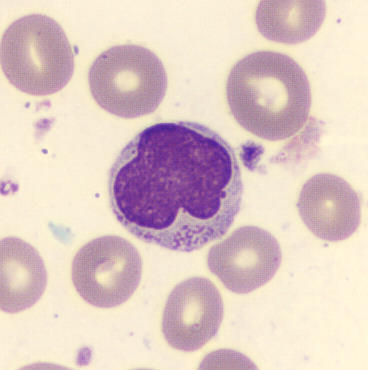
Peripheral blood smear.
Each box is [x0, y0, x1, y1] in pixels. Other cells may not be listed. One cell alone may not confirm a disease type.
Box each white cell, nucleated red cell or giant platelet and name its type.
Large granular lymphocyte: [106, 118, 245, 255]